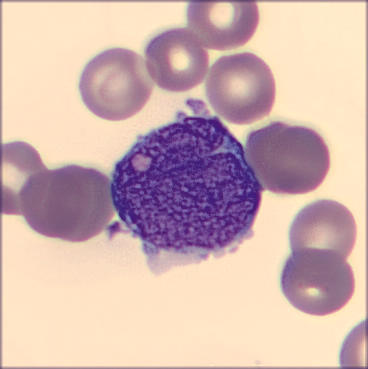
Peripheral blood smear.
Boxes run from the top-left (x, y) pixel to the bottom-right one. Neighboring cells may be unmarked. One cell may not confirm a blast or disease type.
(109, 100) to (263, 274): lymphoblast